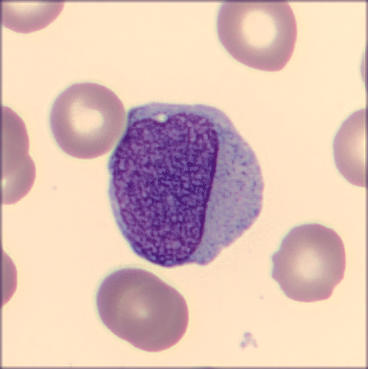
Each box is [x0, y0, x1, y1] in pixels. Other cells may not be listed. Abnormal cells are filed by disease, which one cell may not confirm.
Blood smear, cell morphology.
[104, 100, 264, 269]: monocyte